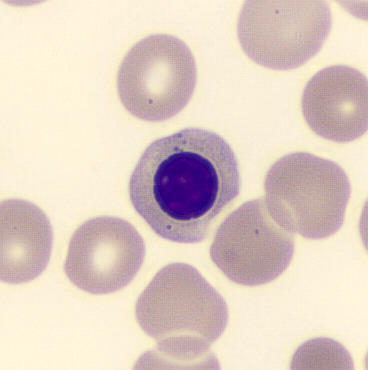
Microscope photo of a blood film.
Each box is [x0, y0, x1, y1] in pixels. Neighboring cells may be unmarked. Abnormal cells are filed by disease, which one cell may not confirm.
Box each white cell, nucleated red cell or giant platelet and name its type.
Erythroblast: [129, 125, 241, 243]